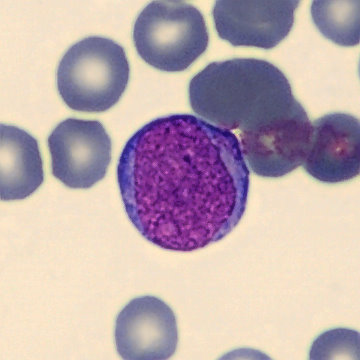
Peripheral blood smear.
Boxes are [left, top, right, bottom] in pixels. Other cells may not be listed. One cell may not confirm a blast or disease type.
Undifferentiated blast: [113, 113, 252, 254]
Undifferentiated blast: [194, 343, 294, 360]